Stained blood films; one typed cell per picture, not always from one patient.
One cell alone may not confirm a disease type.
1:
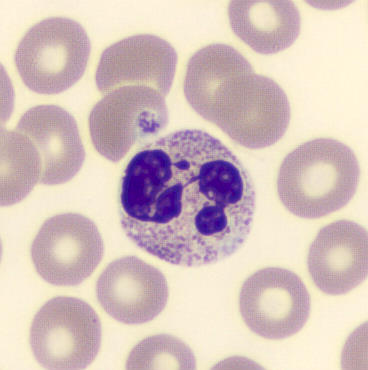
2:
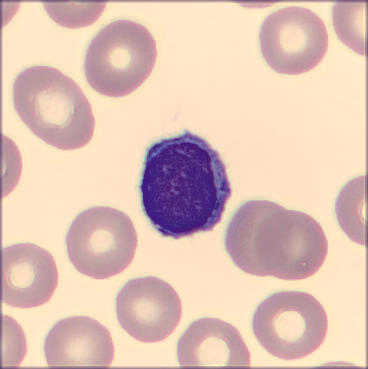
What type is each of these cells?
1: neutrophil
2: lymphoblast